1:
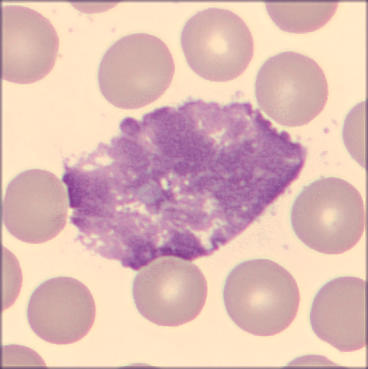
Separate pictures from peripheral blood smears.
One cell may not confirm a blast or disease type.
Lysed cell.
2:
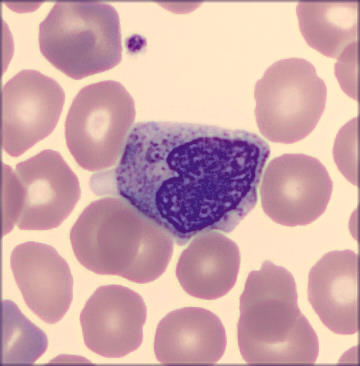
Metamyelocyte.
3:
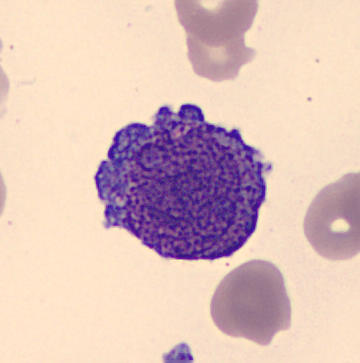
Acute promyelocytic leukemia (AML-M3) cell.
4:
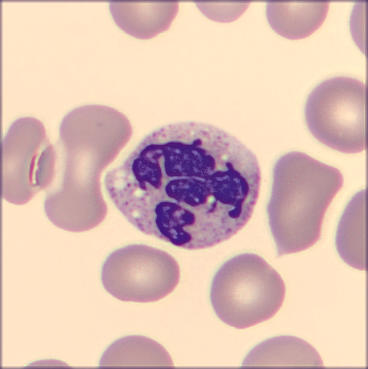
Neutrophil.